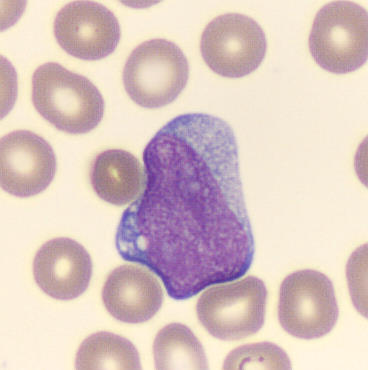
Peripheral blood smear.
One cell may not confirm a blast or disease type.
Undifferentiated blast.